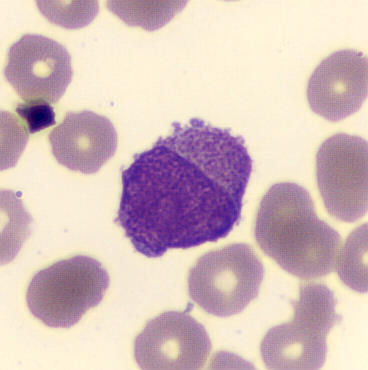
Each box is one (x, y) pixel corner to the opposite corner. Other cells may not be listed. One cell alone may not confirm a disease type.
Microscope photo of a blood film.
Acute promyelocytic leukemia (AML-M3) cell: (113, 118) to (254, 258)